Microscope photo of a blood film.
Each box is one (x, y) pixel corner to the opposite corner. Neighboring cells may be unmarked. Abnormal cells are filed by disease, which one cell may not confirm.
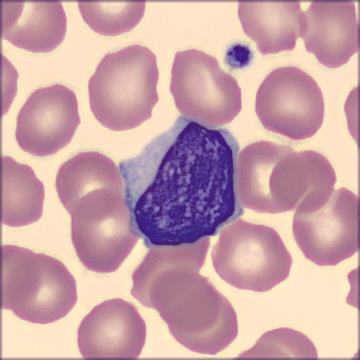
Chronic lymphocytic leukemia cell: (122, 116) to (241, 252)